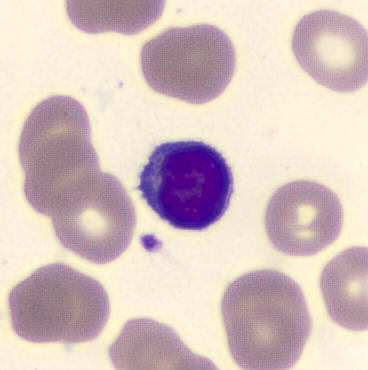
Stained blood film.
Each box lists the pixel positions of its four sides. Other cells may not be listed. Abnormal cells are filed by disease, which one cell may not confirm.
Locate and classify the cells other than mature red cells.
Lymphocyte: left=137, top=136, right=235, bottom=232